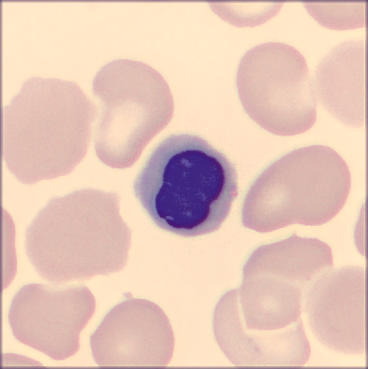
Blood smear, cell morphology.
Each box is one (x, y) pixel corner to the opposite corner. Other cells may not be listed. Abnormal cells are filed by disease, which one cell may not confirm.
Erythroblast: (134, 132) to (237, 238)